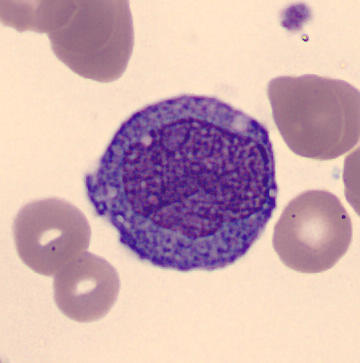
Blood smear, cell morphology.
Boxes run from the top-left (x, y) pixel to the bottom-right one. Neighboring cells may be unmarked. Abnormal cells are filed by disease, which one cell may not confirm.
(82, 90) to (281, 274): monoblast